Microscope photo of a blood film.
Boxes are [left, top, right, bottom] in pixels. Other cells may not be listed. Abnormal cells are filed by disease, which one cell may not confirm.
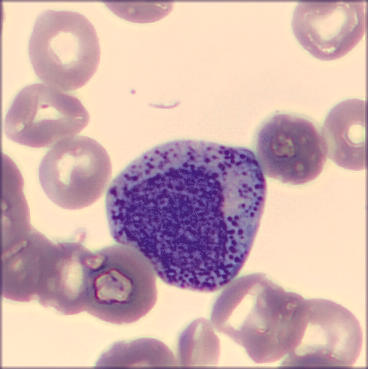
[104, 136, 268, 293]: myelocyte